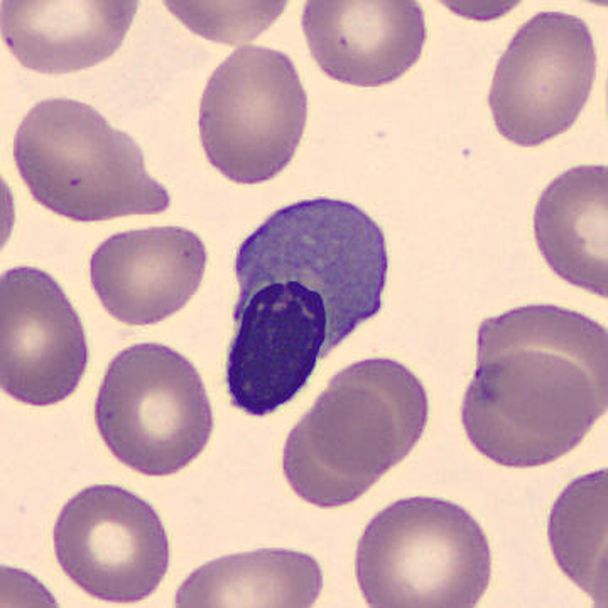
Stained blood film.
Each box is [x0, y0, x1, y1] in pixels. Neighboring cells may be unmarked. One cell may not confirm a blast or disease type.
Erythroblast: [223, 194, 391, 414]